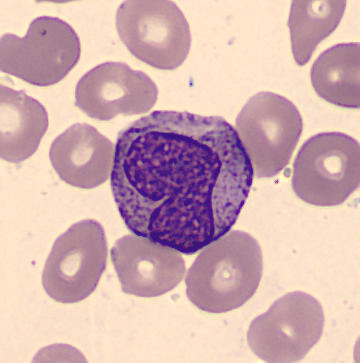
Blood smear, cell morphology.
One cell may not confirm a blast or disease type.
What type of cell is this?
Metamyelocyte.